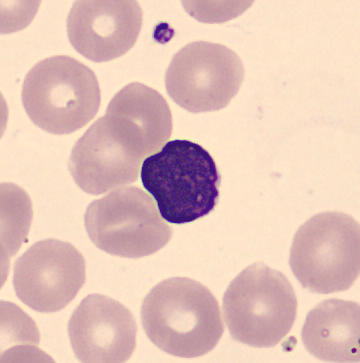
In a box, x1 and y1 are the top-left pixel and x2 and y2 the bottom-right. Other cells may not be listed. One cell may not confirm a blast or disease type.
Microscope photo of a blood film.
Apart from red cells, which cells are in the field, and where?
Follicular lymphoma cell: x1=140 y1=137 x2=220 y2=223